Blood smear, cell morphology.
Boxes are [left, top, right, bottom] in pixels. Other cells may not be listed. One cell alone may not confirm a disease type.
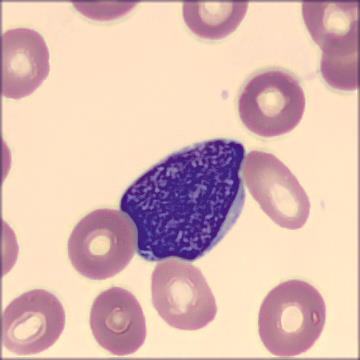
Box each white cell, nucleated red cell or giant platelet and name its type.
Undifferentiated blast: [120, 135, 248, 265]